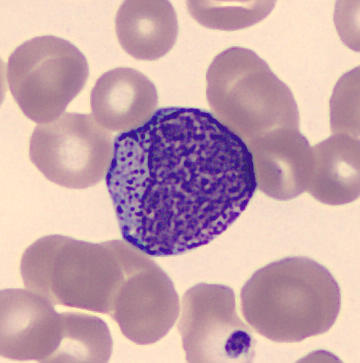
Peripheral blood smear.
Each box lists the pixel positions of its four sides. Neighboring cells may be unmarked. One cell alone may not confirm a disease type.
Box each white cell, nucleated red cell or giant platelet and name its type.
Myelocyte: left=103, top=102, right=256, bottom=257